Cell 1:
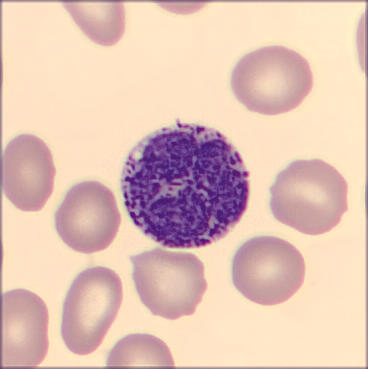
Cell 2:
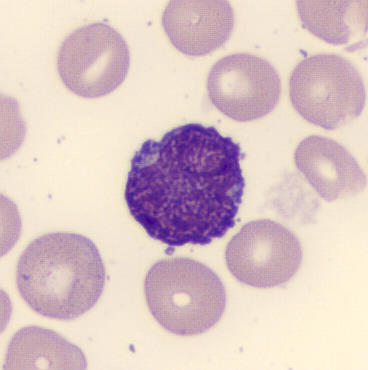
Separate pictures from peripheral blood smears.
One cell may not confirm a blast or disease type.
Cell 1: basophil
Cell 2: lymphoblast